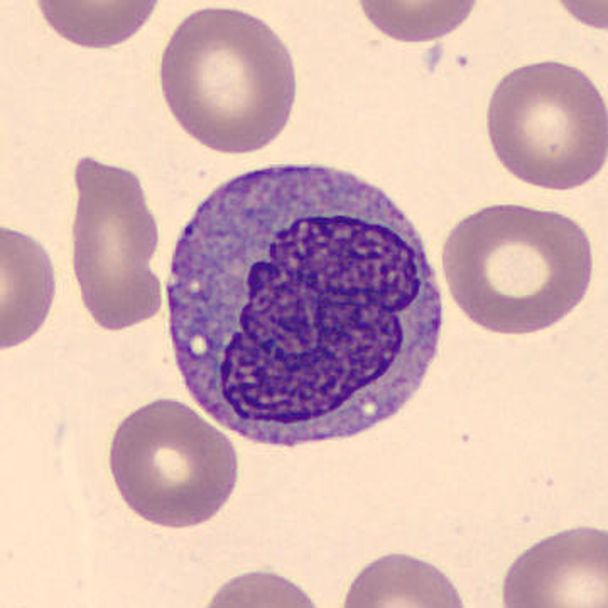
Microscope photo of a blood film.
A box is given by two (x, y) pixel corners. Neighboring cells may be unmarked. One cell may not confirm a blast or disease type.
Monocyte: (163, 162)-(447, 449)